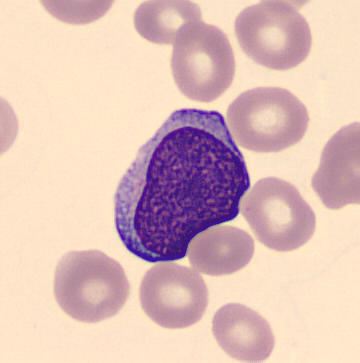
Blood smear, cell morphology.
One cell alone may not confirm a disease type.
Classified as a lymphoblast.